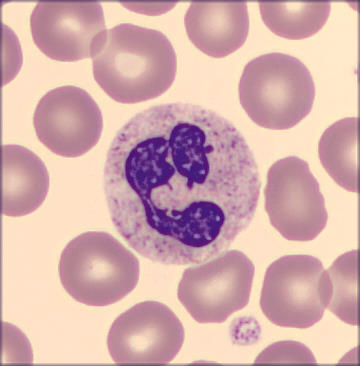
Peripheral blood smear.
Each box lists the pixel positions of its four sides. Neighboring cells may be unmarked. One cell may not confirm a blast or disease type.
Neutrophil: left=101, top=101, right=260, bottom=267